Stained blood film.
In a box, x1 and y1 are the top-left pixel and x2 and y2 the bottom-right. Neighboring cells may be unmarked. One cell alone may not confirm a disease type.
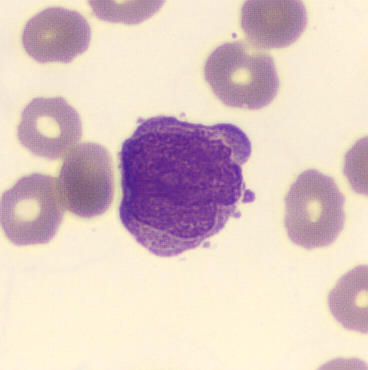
x1=114 y1=113 x2=251 y2=261: acute promyelocytic leukemia (AML-M3) cell